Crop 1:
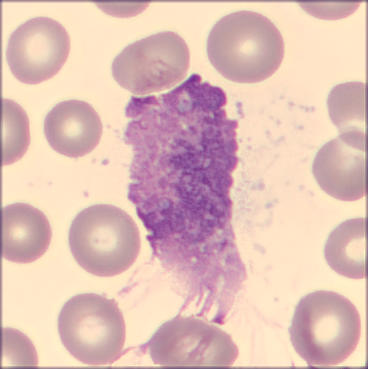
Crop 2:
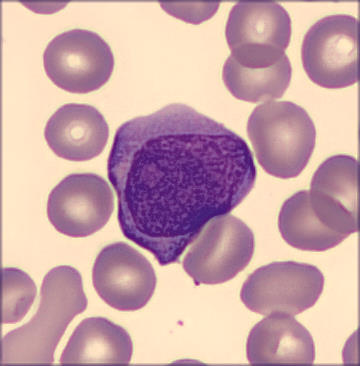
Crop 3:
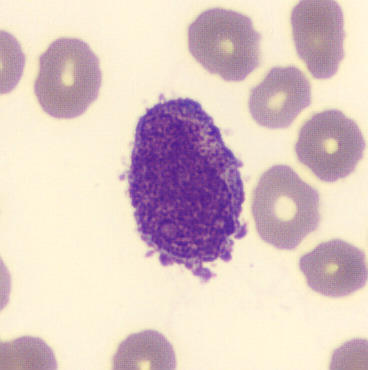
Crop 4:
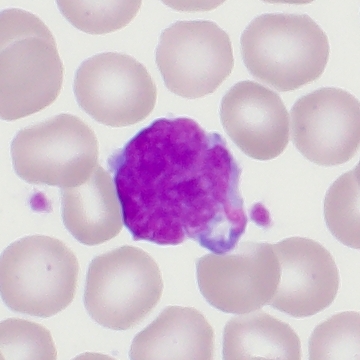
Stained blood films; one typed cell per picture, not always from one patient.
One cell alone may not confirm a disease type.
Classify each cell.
Crop 1: lysed cell
Crop 2: acute promyelocytic leukemia (AML-M3) cell
Crop 3: acute promyelocytic leukemia (AML-M3) cell
Crop 4: follicular lymphoma cell